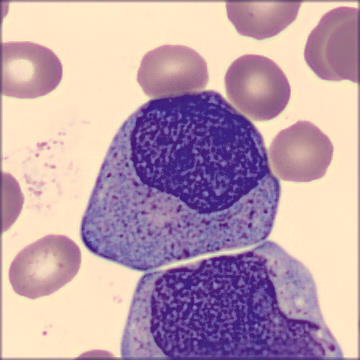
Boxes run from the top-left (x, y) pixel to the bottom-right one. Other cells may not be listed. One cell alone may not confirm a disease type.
Blood smear, cell morphology.
Acute promyelocytic leukemia (AML-M3) cell: (81, 86) to (279, 267)
Acute promyelocytic leukemia (AML-M3) cell: (121, 239) to (346, 360)